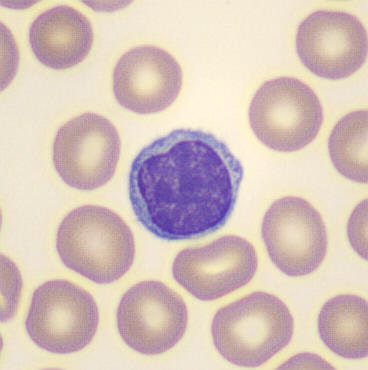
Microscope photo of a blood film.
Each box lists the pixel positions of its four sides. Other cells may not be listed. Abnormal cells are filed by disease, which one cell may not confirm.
Chronic lymphocytic leukemia cell: left=126, top=124, right=246, bottom=242